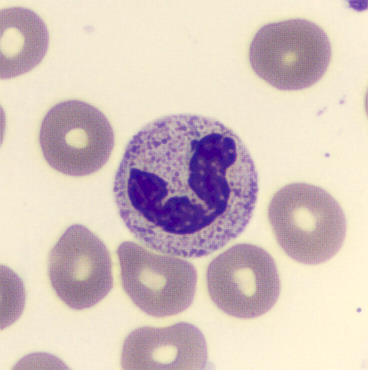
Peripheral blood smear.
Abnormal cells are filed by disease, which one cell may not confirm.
Classified as a neutrophil.